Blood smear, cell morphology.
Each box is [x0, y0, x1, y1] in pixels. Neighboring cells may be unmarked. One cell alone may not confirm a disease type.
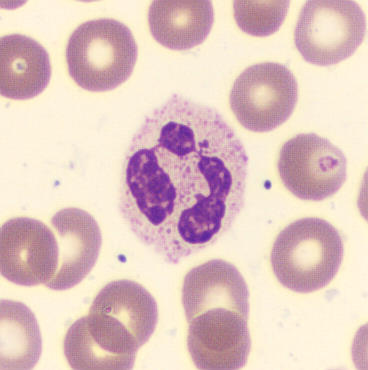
Neutrophil: [114, 95, 251, 265]